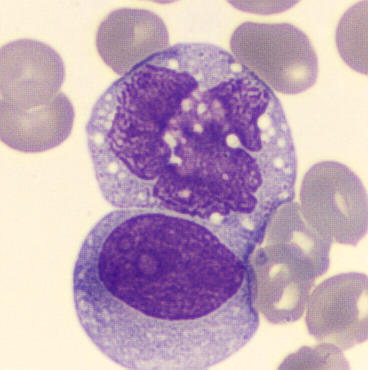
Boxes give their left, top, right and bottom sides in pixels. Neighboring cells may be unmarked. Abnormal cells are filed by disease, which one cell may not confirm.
Peripheral blood smear.
Monoblast: left=71, top=41, right=289, bottom=215
Monoblast: left=72, top=207, right=261, bottom=370